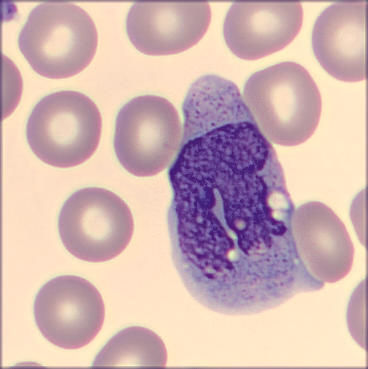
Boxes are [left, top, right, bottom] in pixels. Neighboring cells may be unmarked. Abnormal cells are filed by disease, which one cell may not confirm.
Microscope photo of a blood film.
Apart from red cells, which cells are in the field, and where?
Monocyte: [163, 72, 302, 318]